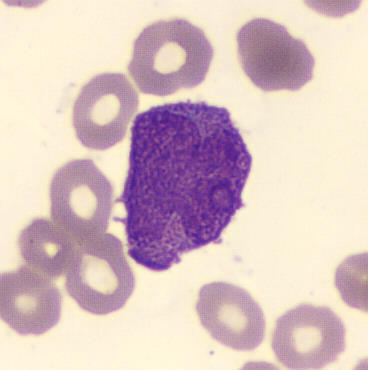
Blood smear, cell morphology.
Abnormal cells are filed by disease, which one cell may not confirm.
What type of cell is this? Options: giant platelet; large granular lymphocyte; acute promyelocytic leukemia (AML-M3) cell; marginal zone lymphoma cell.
This is an acute promyelocytic leukemia (AML-M3) cell.